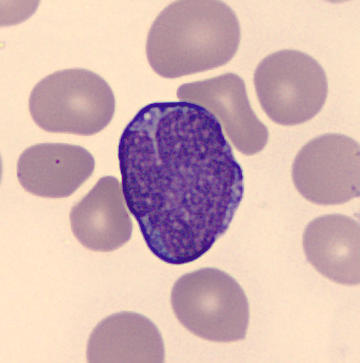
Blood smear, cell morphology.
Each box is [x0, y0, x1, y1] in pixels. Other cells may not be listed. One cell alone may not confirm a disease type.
[117, 100, 247, 263]: myeloblast